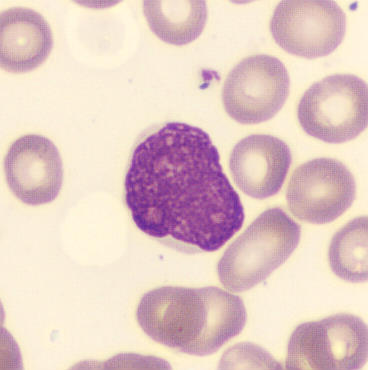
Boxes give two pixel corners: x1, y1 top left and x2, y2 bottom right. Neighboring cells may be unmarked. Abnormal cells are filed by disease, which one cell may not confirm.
Blood smear, cell morphology.
x1=121 y1=119 x2=245 y2=257: lymphoblast